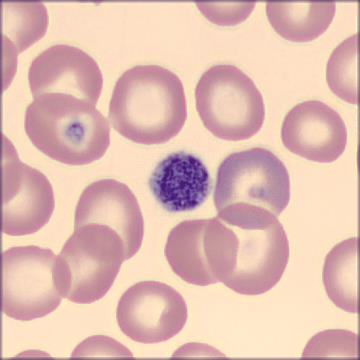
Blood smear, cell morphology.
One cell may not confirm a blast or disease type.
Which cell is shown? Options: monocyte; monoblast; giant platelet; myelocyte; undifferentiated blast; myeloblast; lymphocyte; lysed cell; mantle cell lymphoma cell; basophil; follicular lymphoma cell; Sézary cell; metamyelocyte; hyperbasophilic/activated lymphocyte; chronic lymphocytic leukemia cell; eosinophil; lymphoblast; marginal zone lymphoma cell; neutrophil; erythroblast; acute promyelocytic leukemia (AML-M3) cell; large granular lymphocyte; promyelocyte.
Giant platelet.